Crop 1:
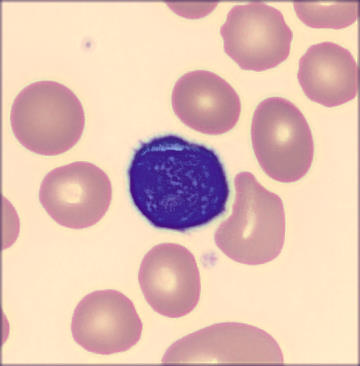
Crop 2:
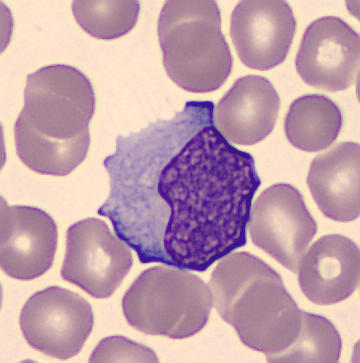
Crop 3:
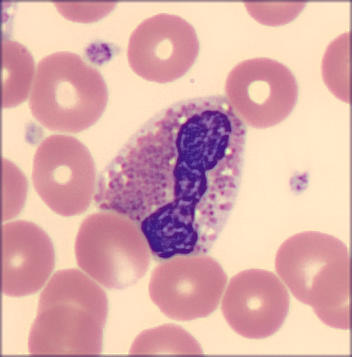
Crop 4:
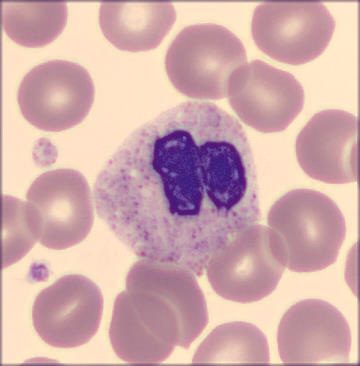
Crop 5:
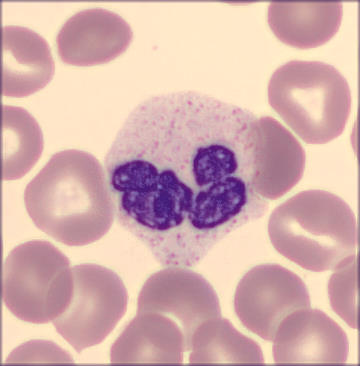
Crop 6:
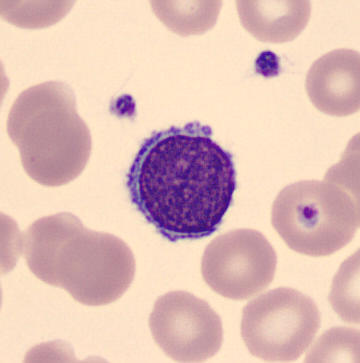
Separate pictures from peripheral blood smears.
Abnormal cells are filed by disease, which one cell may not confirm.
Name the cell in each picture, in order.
Crop 1: lymphocyte
Crop 2: hyperbasophilic/activated lymphocyte
Crop 3: eosinophil
Crop 4: neutrophil
Crop 5: neutrophil
Crop 6: marginal zone lymphoma cell